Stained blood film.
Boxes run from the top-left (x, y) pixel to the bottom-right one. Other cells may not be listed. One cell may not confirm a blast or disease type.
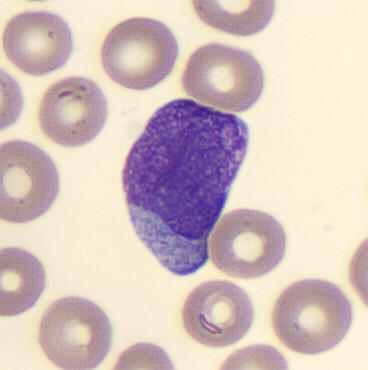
(118, 98) to (255, 276): myeloblast